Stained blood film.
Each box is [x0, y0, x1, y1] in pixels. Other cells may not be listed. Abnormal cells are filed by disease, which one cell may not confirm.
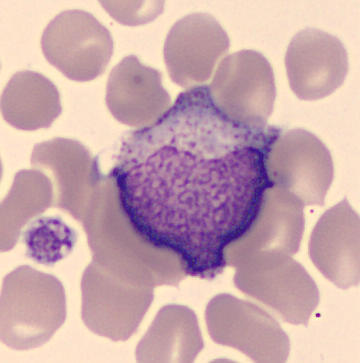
[88, 86, 276, 286]: myelocyte